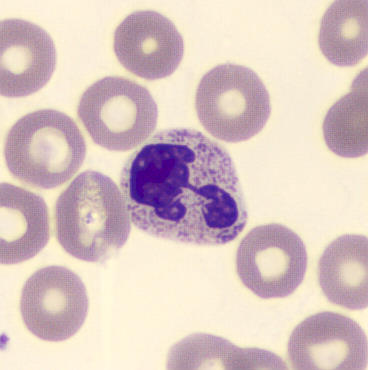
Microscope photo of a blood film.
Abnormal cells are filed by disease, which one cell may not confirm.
The cell is a neutrophil.